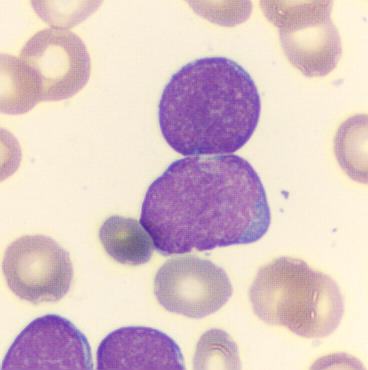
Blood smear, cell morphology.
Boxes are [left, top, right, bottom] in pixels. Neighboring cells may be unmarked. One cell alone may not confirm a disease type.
[139, 152, 273, 257]: lymphoblast
[155, 52, 264, 158]: lymphoblast